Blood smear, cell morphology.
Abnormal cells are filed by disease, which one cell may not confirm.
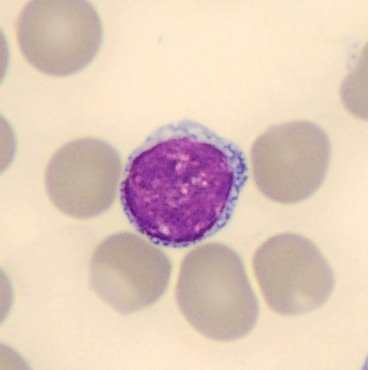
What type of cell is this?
The cell is a chronic lymphocytic leukemia cell.